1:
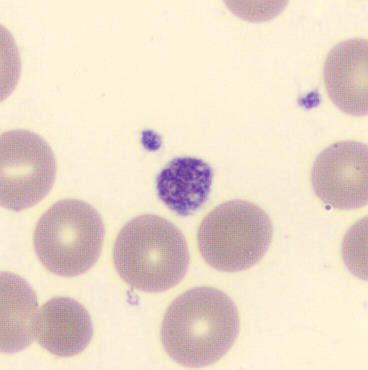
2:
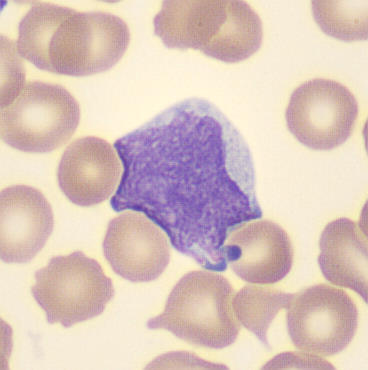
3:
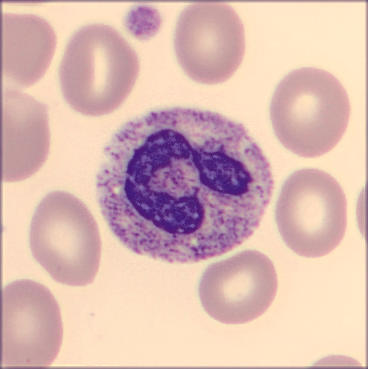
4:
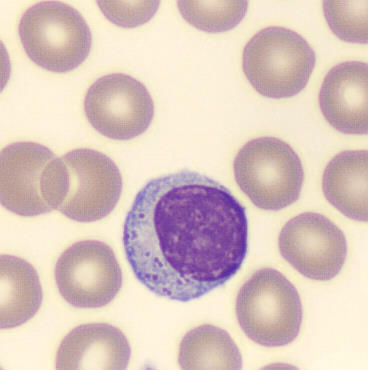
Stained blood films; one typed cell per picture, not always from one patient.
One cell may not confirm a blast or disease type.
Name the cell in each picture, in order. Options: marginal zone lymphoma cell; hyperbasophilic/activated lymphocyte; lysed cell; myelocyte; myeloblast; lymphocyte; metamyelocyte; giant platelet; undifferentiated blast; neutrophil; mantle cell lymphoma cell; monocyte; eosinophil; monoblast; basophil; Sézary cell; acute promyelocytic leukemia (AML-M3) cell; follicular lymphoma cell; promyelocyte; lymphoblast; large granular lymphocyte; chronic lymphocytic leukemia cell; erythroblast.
1: giant platelet
2: undifferentiated blast
3: neutrophil
4: large granular lymphocyte